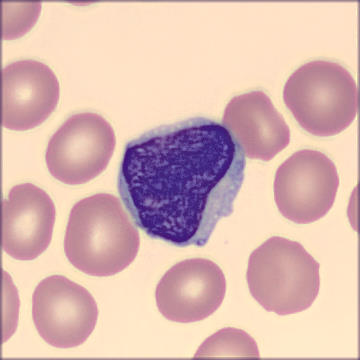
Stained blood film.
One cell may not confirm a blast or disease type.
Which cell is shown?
The cell is a chronic lymphocytic leukemia cell.